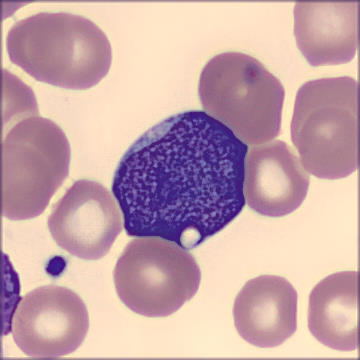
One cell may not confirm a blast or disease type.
Blood smear, cell morphology.
Undifferentiated blast.